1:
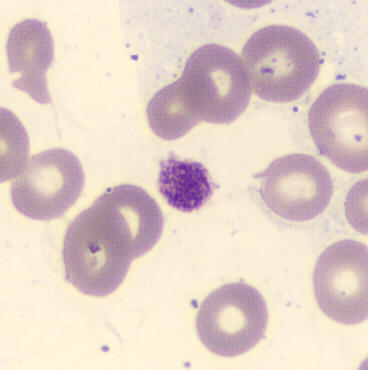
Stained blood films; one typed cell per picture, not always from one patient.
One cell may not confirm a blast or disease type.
Giant platelet.
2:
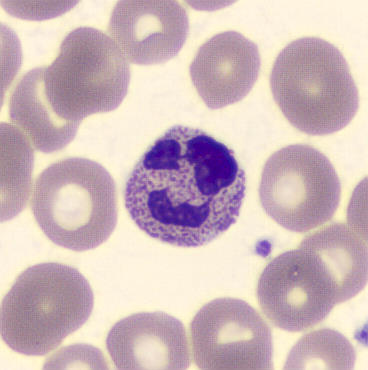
Neutrophil.
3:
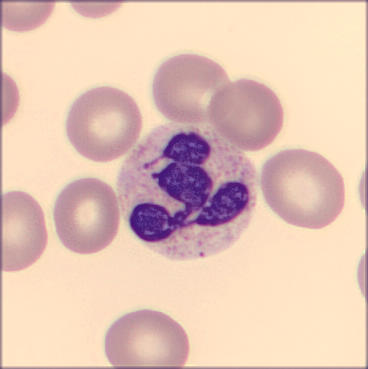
Neutrophil.
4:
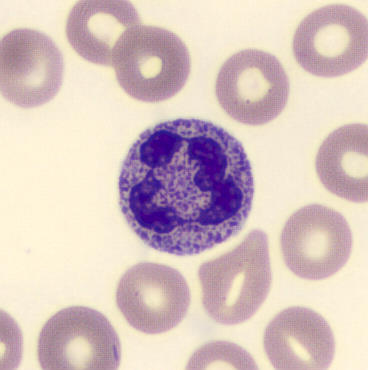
Neutrophil.
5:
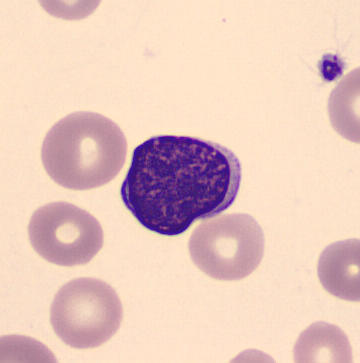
Lymphocyte.
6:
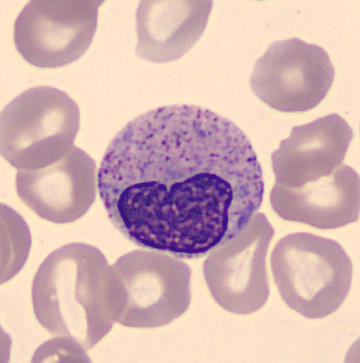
Metamyelocyte.